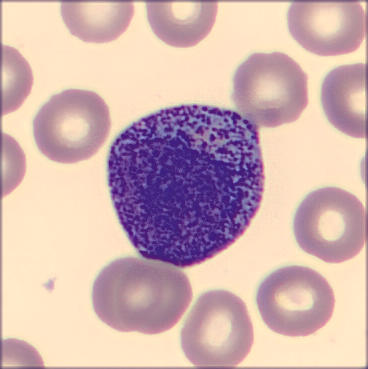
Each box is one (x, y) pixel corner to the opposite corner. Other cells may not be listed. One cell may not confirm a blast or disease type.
Stained blood film.
Promyelocyte: (104, 101) to (267, 269)